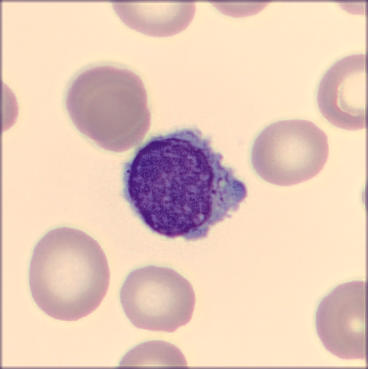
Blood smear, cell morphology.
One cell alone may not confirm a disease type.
Cell type: large granular lymphocyte.